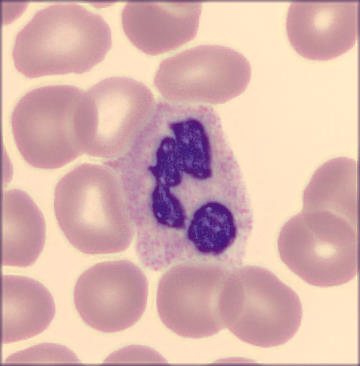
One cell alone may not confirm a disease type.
Stained blood film.
Neutrophil.